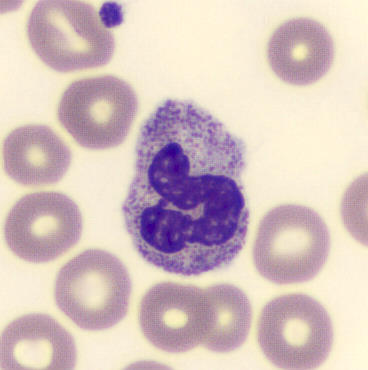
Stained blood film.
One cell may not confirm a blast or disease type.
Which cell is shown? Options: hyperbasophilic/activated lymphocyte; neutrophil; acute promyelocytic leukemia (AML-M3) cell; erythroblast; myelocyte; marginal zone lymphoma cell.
Neutrophil.